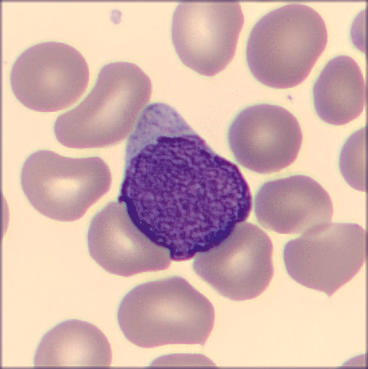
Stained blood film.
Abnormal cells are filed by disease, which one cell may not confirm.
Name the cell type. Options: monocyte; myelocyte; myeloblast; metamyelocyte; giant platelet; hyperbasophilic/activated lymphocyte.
Myeloblast.